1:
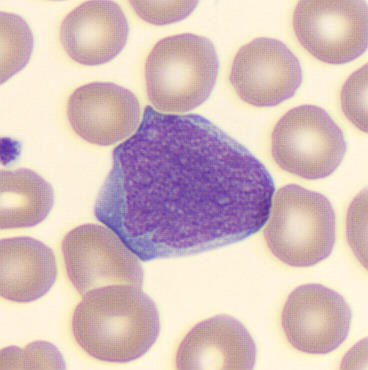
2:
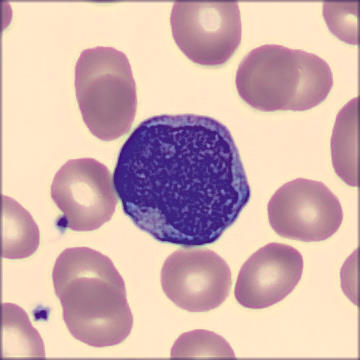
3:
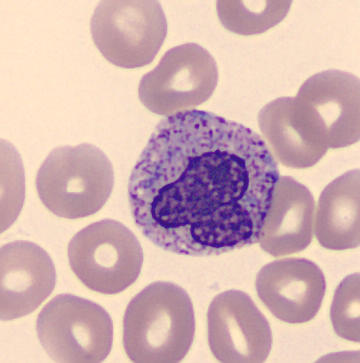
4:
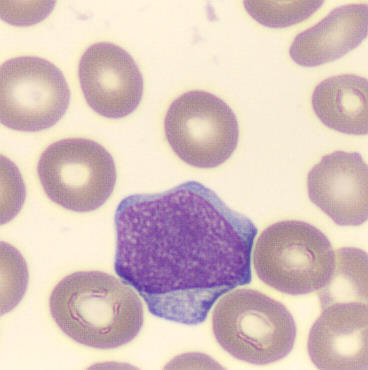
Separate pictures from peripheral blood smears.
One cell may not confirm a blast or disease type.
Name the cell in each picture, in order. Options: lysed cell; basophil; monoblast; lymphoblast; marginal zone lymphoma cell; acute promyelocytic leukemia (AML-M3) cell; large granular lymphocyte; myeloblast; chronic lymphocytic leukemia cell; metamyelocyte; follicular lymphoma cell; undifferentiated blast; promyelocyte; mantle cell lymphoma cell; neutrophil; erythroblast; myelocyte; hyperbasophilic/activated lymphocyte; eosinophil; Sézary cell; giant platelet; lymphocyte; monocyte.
1: mantle cell lymphoma cell
2: acute promyelocytic leukemia (AML-M3) cell
3: metamyelocyte
4: undifferentiated blast